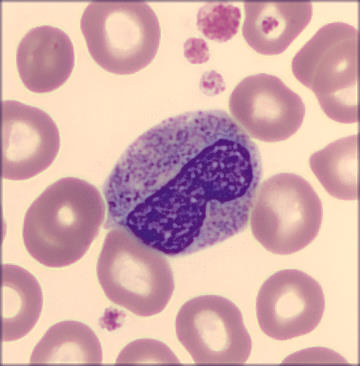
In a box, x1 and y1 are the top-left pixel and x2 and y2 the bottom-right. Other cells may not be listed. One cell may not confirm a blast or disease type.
Blood smear, cell morphology.
Metamyelocyte: x1=103 y1=106 x2=263 y2=257